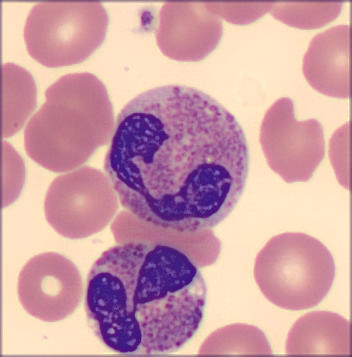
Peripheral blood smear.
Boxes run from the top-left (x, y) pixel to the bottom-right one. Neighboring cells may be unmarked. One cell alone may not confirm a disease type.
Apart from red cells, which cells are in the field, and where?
Eosinophil: (85, 228) to (210, 355)
Eosinophil: (105, 81) to (250, 239)